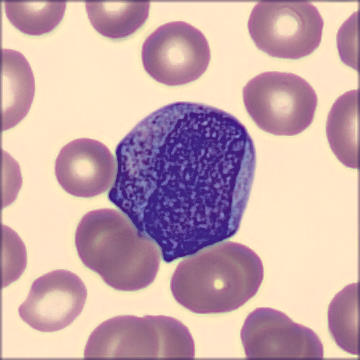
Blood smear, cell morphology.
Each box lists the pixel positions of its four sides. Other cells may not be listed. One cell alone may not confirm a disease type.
Acute promyelocytic leukemia (AML-M3) cell: left=107, top=100, right=258, bottom=261